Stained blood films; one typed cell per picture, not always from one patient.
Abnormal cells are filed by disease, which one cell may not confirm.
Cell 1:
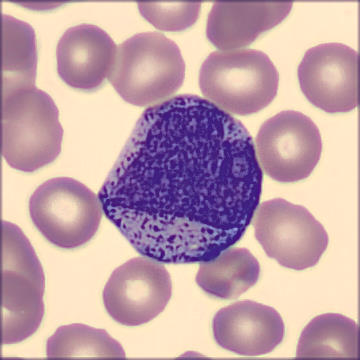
Acute promyelocytic leukemia (AML-M3) cell.
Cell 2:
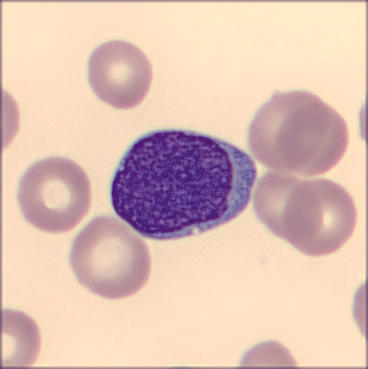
Myeloblast.
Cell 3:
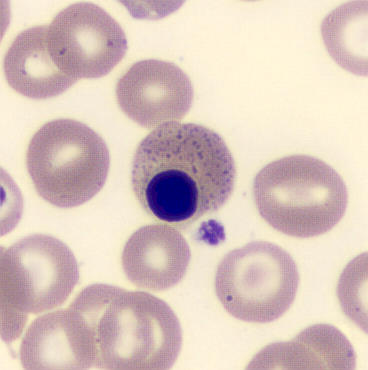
Erythroblast.